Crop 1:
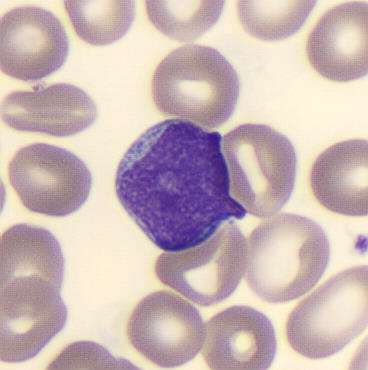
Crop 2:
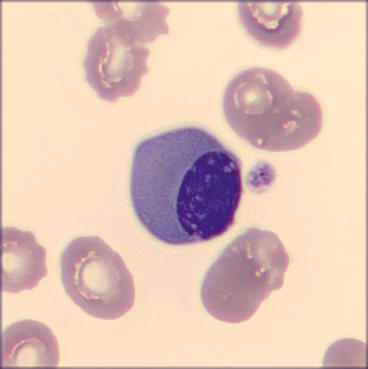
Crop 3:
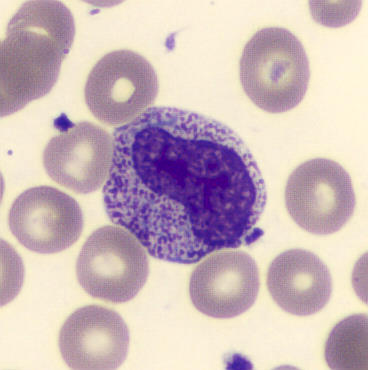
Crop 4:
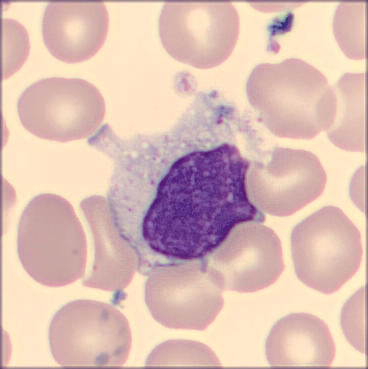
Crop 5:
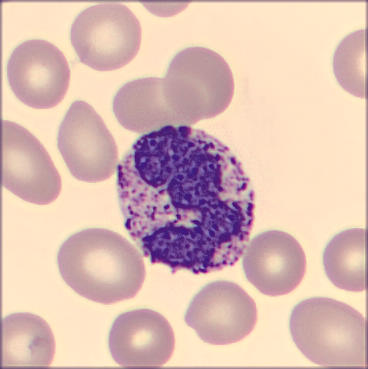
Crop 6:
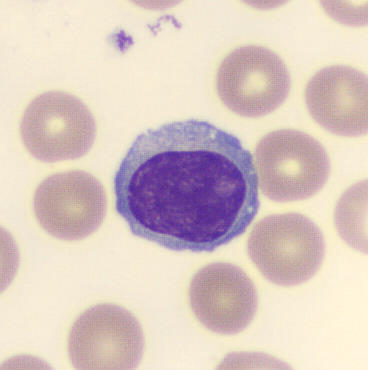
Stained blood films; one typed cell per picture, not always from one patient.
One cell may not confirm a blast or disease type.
Crop 1: undifferentiated blast
Crop 2: erythroblast
Crop 3: metamyelocyte
Crop 4: large granular lymphocyte
Crop 5: basophil
Crop 6: marginal zone lymphoma cell